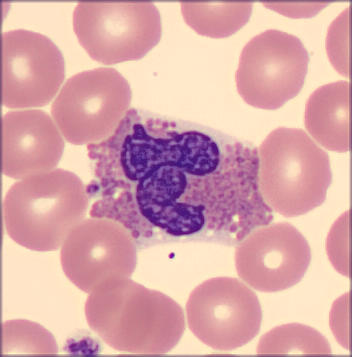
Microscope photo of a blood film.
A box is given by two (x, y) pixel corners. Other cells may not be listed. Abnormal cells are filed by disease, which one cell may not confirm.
(85, 105)-(273, 253): eosinophil